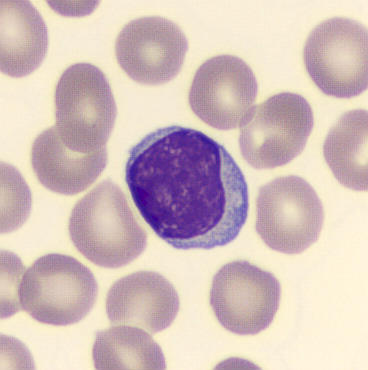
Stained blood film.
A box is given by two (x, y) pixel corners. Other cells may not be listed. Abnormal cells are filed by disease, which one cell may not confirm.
(124, 122)-(251, 253): marginal zone lymphoma cell